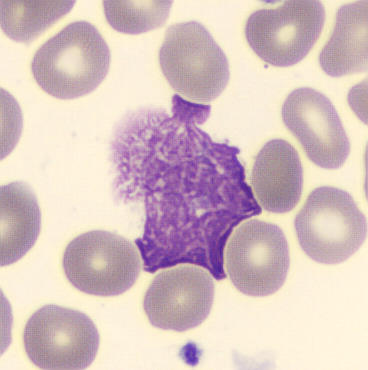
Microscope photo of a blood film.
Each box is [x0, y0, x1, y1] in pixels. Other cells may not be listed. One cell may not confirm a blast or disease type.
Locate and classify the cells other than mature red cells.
Lysed cell: [106, 98, 260, 281]